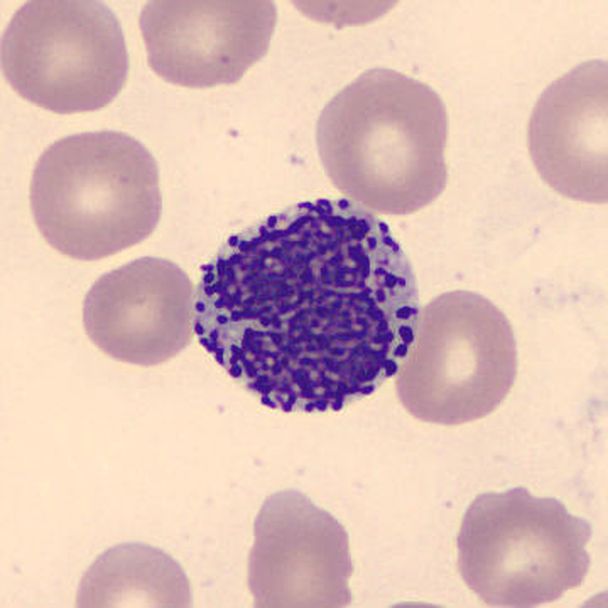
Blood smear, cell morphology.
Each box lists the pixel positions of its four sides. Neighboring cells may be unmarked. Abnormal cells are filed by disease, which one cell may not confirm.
left=193, top=195, right=422, bottom=417: basophil